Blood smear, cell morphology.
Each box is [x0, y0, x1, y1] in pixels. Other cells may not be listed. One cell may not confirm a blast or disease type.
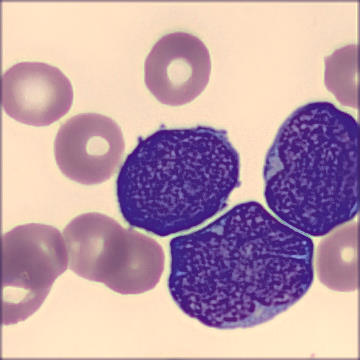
Undifferentiated blast: [116, 121, 241, 238]
Undifferentiated blast: [165, 201, 316, 330]
Undifferentiated blast: [260, 99, 360, 237]
3 cells are marked: undifferentiated blast (3).